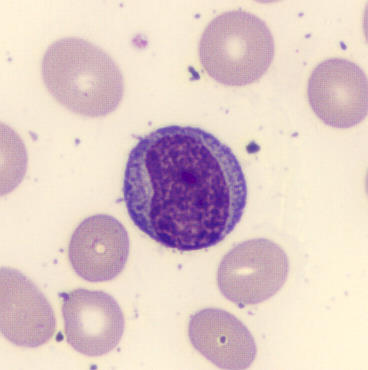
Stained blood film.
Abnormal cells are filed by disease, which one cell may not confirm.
The cell is a lymphoblast.